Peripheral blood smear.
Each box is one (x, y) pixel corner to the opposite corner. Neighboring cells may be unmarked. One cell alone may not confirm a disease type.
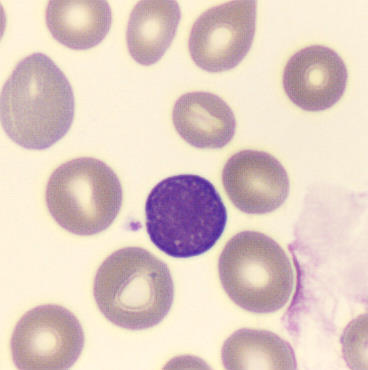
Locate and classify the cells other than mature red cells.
Follicular lymphoma cell: (141, 169) to (229, 259)